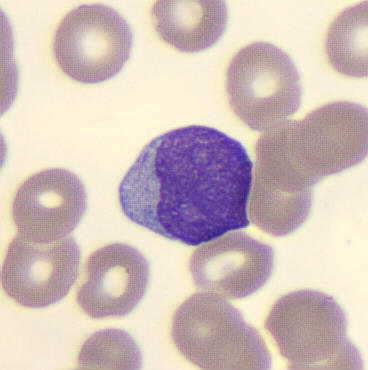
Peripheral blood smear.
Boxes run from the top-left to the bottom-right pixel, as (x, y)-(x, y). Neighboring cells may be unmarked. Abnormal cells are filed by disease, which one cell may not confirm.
Myeloblast: (115, 120)-(258, 247)